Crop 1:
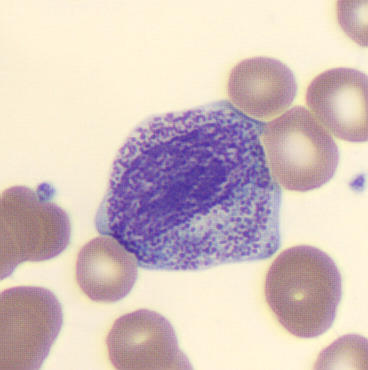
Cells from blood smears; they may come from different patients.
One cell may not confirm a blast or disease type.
Promyelocyte.
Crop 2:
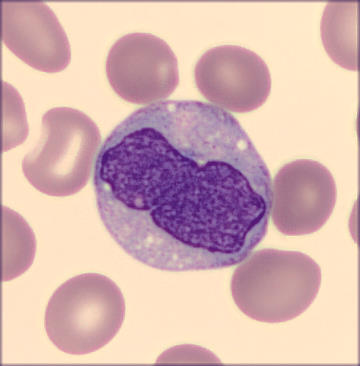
Monocyte.
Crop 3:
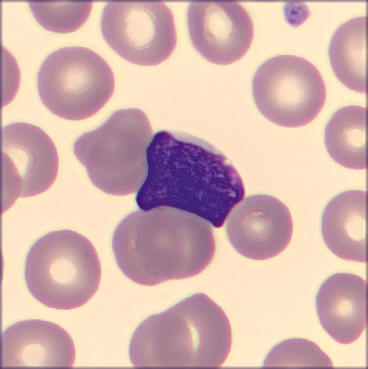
Follicular lymphoma cell.
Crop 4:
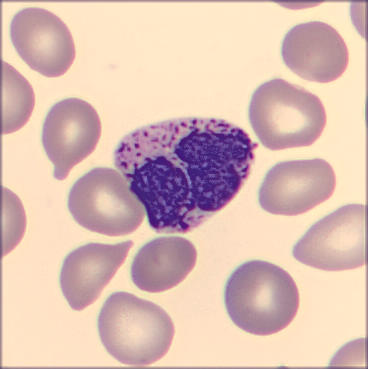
Basophil.
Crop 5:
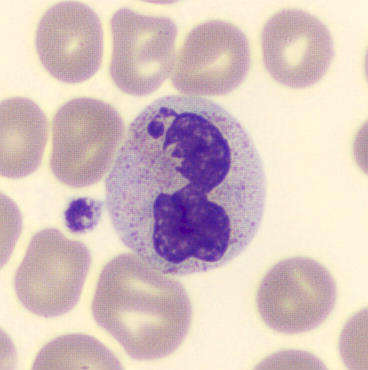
Neutrophil.
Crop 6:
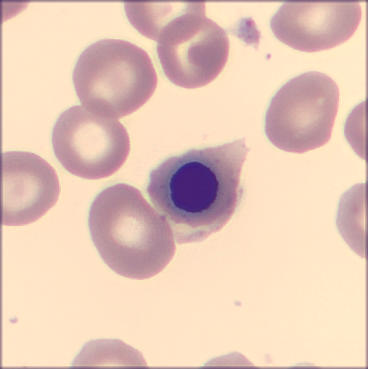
Erythroblast.
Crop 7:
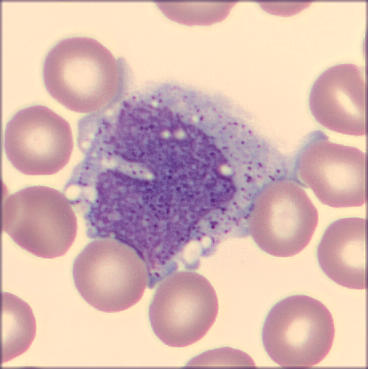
Monocyte.
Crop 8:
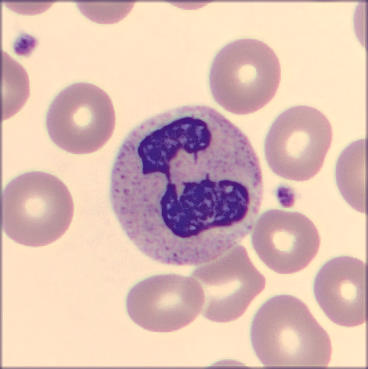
Neutrophil.